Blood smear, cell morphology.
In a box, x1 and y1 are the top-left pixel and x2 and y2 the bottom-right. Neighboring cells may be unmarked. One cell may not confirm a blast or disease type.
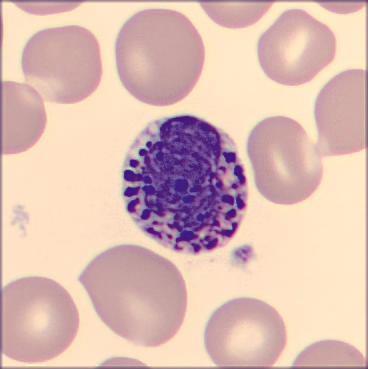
Basophil: x1=119 y1=111 x2=248 y2=257